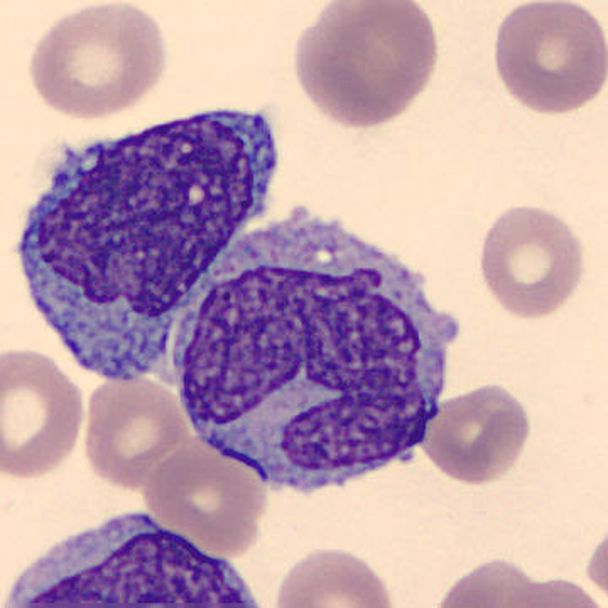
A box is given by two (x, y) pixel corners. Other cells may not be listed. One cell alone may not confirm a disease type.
Peripheral blood smear.
(15, 109)-(278, 387): monoblast
(168, 208)-(458, 495): monoblast